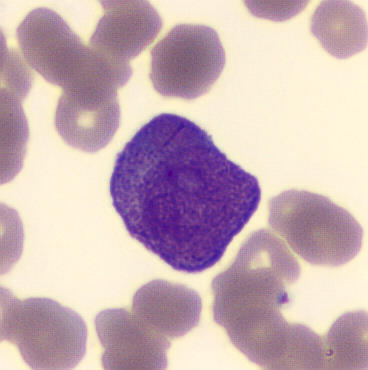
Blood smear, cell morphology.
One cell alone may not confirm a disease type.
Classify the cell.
Acute promyelocytic leukemia (AML-M3) cell.